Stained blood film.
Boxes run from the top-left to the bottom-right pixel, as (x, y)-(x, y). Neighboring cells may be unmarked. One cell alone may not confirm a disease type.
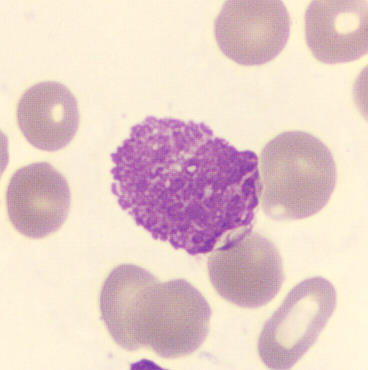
Lysed cell: (106, 113)-(263, 259)